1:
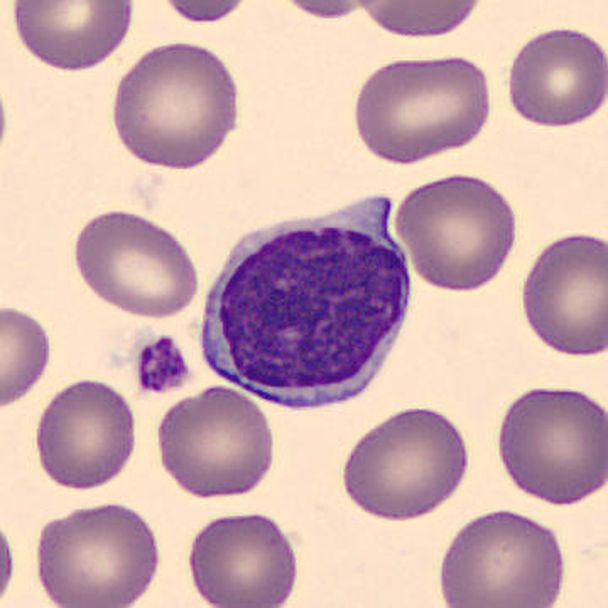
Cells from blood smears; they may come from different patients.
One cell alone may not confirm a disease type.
Marginal zone lymphoma cell.
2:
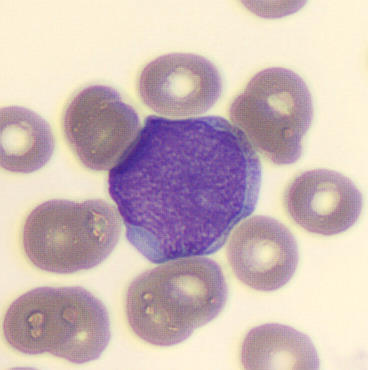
Myeloblast.
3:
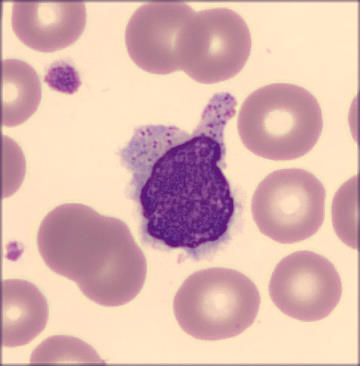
Large granular lymphocyte.